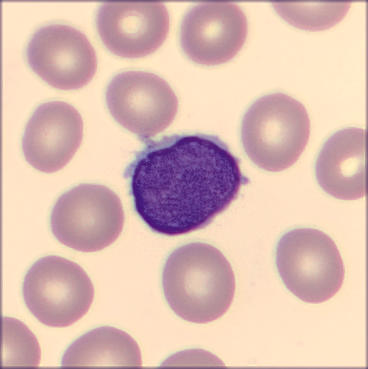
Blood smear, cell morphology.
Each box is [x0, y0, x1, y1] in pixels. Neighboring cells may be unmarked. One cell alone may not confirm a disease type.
Follicular lymphoma cell: [125, 132, 241, 238]